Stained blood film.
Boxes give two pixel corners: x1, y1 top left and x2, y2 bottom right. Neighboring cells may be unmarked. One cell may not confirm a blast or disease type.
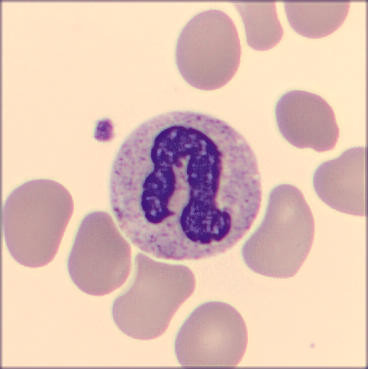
Neutrophil: x1=107 y1=108 x2=263 y2=262